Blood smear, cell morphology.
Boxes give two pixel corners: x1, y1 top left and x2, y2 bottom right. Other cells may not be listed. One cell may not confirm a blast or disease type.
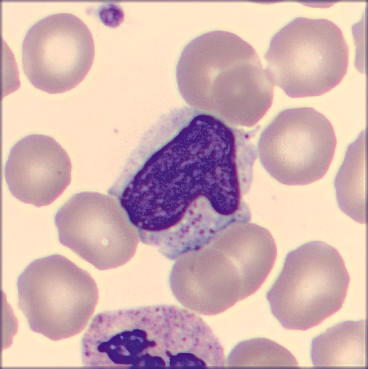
x1=107 y1=106 x2=254 y2=260: large granular lymphocyte